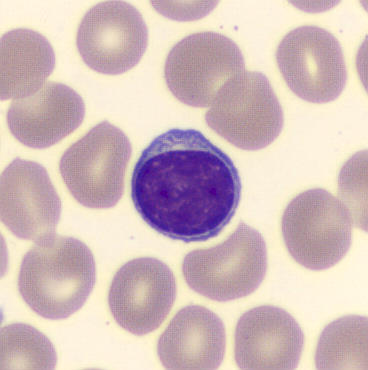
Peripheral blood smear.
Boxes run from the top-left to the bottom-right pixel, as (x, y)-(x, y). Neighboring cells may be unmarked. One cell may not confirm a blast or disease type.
Lymphocyte: (129, 124)-(243, 244)